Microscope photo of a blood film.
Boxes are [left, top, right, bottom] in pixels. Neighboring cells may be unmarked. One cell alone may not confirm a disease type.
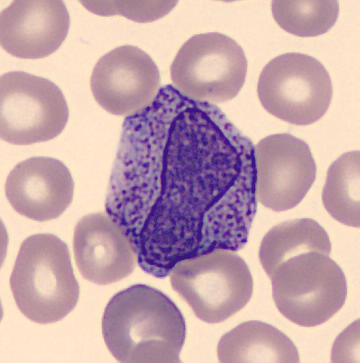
[102, 82, 256, 277]: metamyelocyte